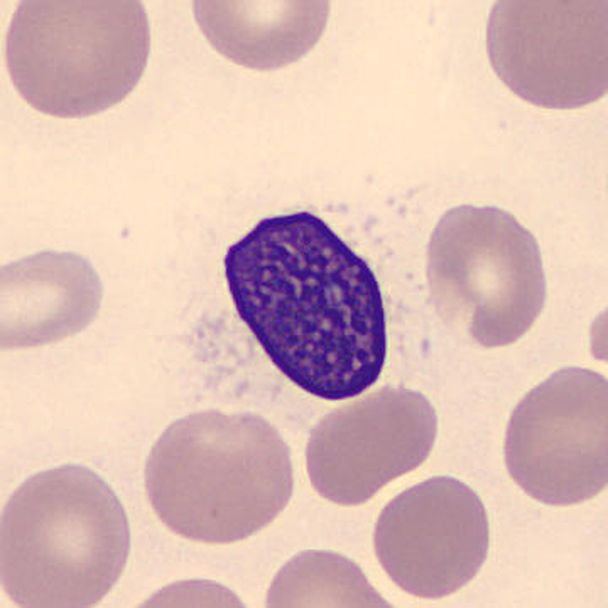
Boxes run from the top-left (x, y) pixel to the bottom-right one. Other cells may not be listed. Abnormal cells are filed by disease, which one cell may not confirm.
Microscope photo of a blood film.
Lysed cell: (222, 206) to (390, 402)